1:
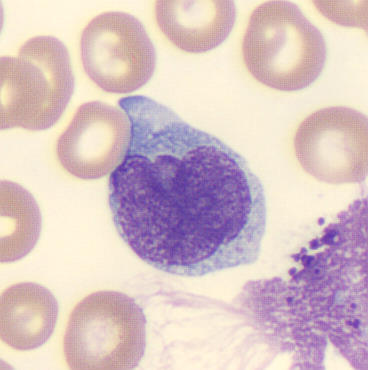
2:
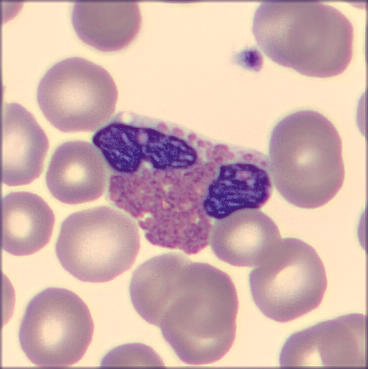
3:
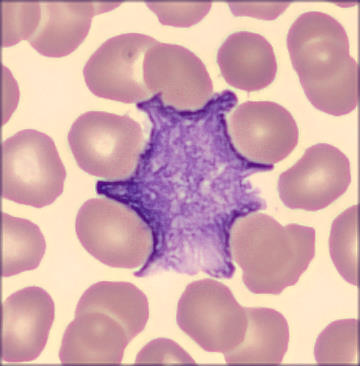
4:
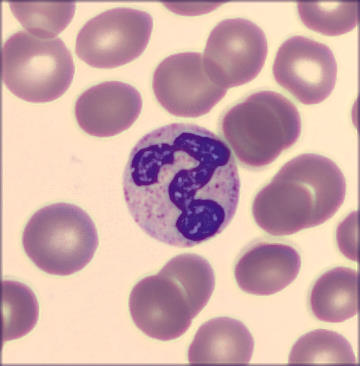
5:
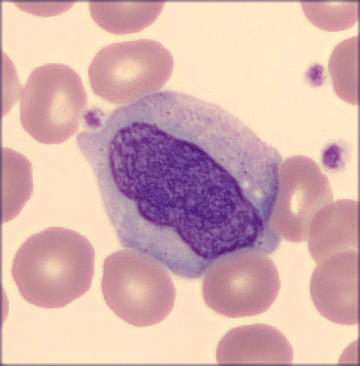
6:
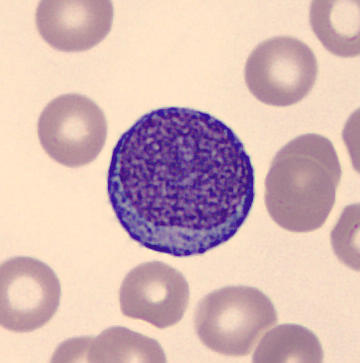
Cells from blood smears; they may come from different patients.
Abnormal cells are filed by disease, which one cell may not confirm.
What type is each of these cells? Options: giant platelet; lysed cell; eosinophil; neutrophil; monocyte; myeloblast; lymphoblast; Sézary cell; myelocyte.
1: lymphoblast
2: eosinophil
3: lysed cell
4: neutrophil
5: monocyte
6: myeloblast